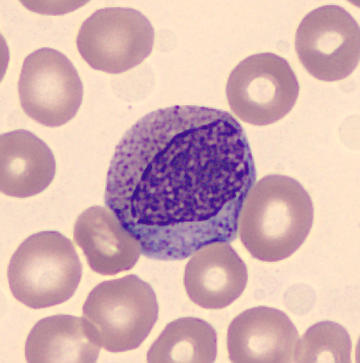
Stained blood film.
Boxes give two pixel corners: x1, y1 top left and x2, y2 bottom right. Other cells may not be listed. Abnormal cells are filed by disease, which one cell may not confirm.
Myelocyte: x1=102 y1=104 x2=256 y2=261